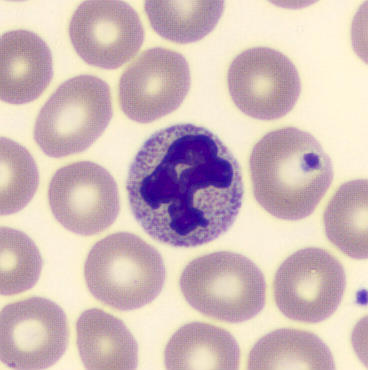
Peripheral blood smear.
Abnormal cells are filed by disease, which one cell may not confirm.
Cell type: neutrophil.